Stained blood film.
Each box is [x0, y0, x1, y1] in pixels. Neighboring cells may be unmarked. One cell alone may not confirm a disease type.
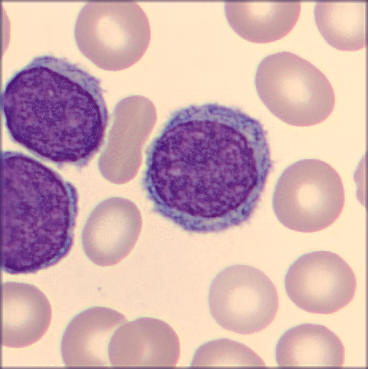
3 cells are marked: marginal zone lymphoma cell (3).
Marginal zone lymphoma cell: [0, 142, 83, 294]
Marginal zone lymphoma cell: [1, 51, 91, 150]
Marginal zone lymphoma cell: [141, 100, 274, 237]